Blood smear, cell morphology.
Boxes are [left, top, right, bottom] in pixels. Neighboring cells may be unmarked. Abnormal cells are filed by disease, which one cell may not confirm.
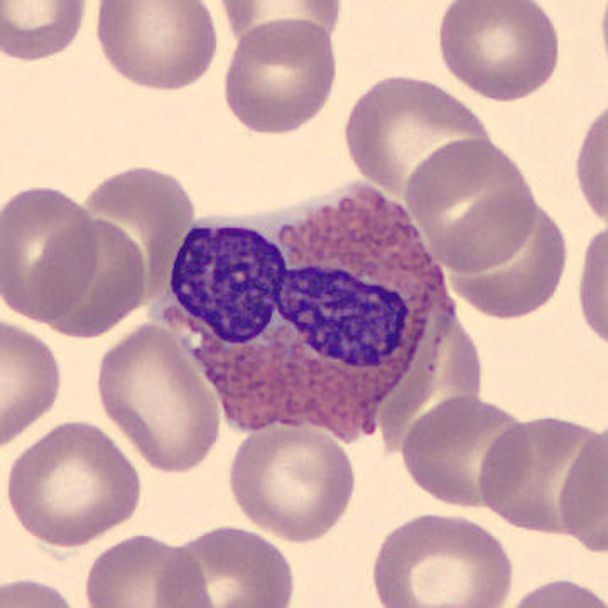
[169, 180, 461, 450]: eosinophil